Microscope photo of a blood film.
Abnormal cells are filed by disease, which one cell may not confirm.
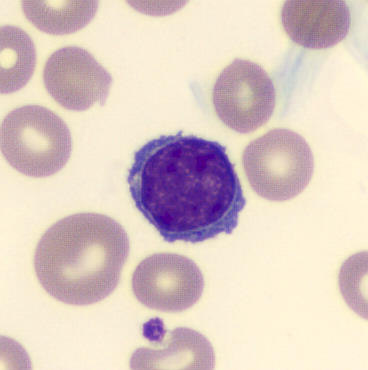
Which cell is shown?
Lymphocyte.